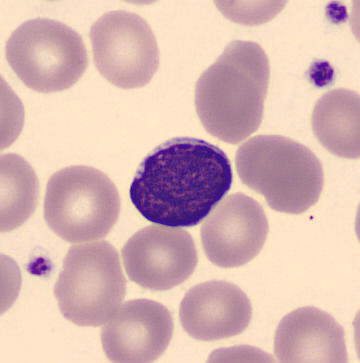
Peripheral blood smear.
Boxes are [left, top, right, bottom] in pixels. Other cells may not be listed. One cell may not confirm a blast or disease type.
Chronic lymphocytic leukemia cell: [129, 134, 231, 227]